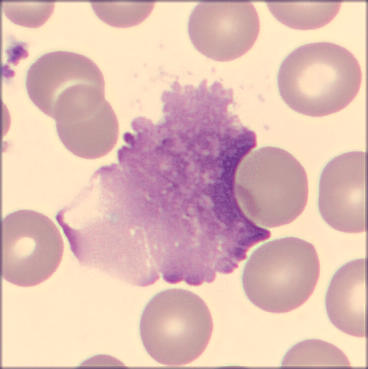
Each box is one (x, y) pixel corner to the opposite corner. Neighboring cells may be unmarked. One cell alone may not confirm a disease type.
Microscope photo of a blood film.
Lysed cell: (115, 84) to (264, 285)